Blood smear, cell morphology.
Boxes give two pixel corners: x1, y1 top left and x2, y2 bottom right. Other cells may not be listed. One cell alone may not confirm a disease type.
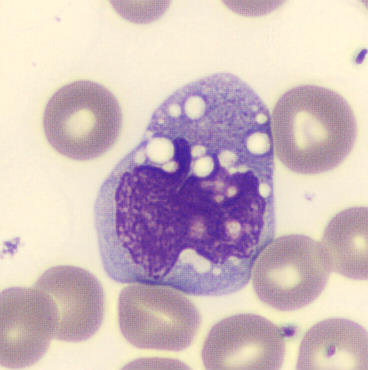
Monocyte: x1=91 y1=66 x2=274 y2=299